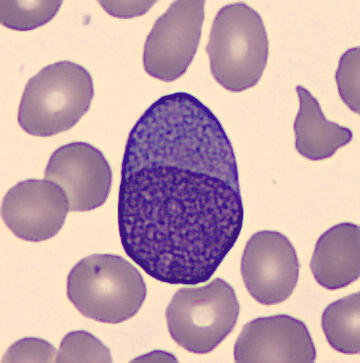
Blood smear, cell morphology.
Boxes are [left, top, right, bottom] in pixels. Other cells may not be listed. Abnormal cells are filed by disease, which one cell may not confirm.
Myeloblast: [115, 89, 244, 288]